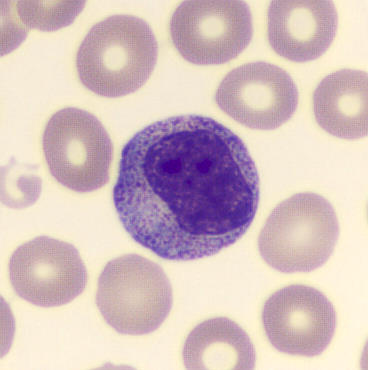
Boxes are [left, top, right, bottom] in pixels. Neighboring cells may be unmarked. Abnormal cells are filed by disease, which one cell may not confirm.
Blood smear, cell morphology.
[110, 111, 264, 264]: myelocyte